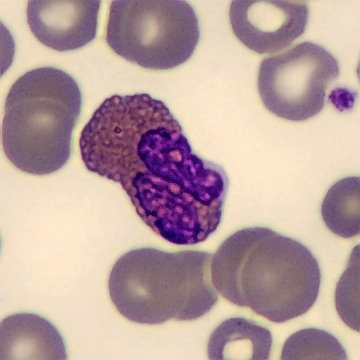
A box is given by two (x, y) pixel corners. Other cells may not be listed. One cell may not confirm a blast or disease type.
Blood smear, cell morphology.
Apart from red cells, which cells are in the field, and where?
Eosinophil: (77, 90)-(231, 247)